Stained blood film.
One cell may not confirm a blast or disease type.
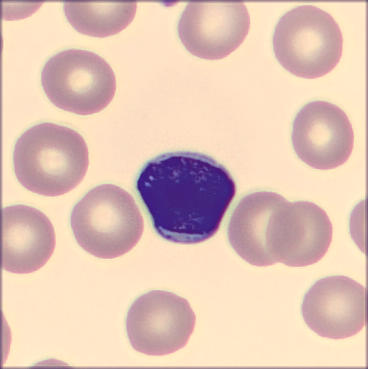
Classified as a chronic lymphocytic leukemia cell.